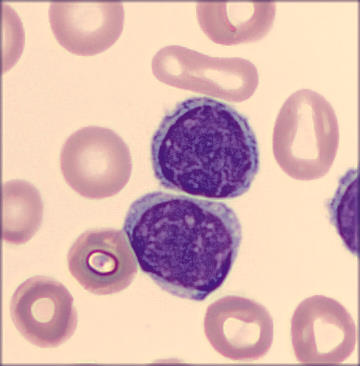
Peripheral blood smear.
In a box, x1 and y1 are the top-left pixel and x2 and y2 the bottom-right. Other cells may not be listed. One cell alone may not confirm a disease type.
Chronic lymphocytic leukemia cell: x1=123 y1=190 x2=242 y2=301
Chronic lymphocytic leukemia cell: x1=148 y1=95 x2=260 y2=200